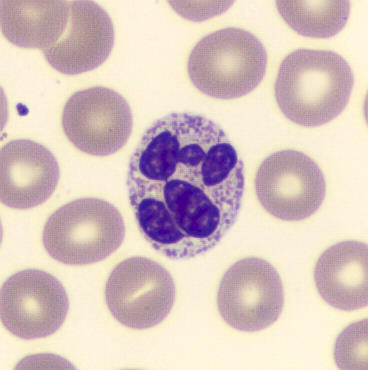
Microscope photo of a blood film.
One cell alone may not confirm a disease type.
Neutrophil.